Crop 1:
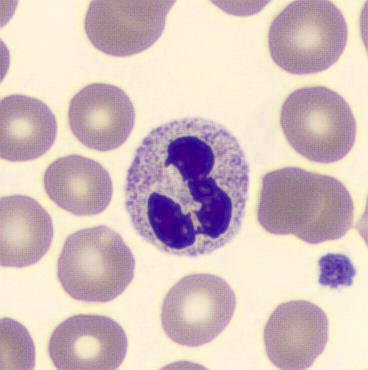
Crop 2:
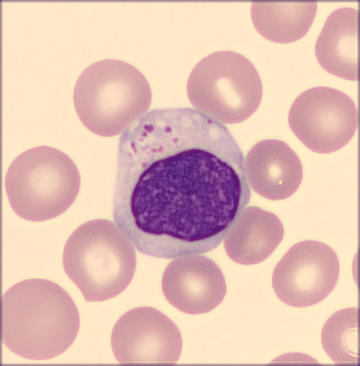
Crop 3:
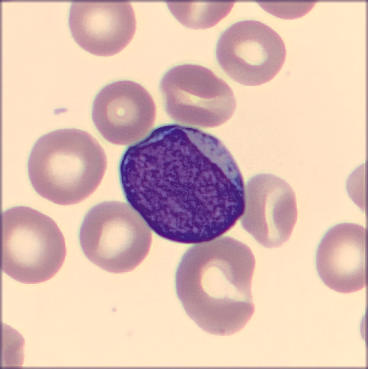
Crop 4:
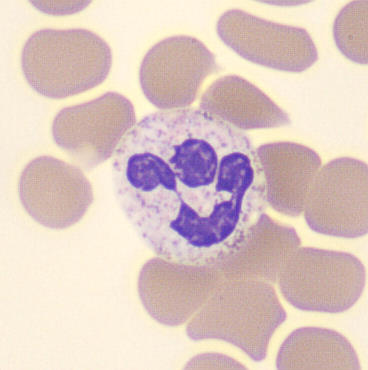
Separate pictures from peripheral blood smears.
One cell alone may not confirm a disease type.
Crop 1: neutrophil
Crop 2: large granular lymphocyte
Crop 3: undifferentiated blast
Crop 4: neutrophil